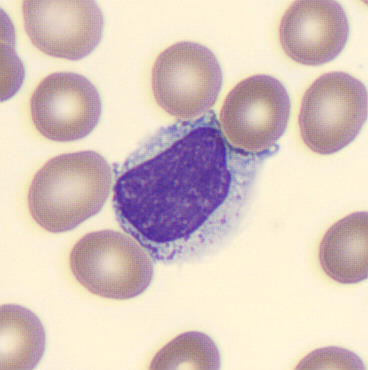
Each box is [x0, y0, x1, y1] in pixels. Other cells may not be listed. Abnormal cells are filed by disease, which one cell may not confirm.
Microscope photo of a blood film.
Large granular lymphocyte: [111, 110, 266, 266]